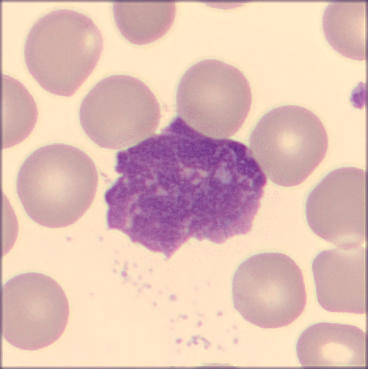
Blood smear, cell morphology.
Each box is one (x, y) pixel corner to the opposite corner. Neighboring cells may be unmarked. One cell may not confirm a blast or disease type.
Lysed cell: (103, 118) to (266, 256)